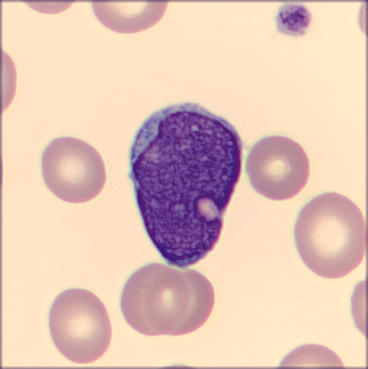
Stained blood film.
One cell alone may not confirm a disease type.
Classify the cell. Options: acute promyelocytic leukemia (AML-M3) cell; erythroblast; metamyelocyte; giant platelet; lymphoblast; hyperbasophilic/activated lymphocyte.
The cell is a lymphoblast.